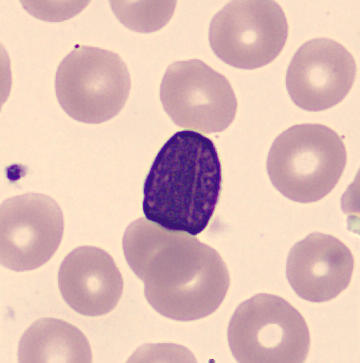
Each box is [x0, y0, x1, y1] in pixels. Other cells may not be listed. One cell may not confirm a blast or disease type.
Microscope photo of a blood film.
[141, 129, 223, 235]: follicular lymphoma cell